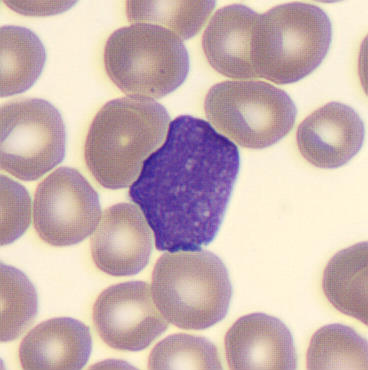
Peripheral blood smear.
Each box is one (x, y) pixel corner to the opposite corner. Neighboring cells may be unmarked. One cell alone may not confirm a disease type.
Undifferentiated blast: (127, 111) to (244, 253)